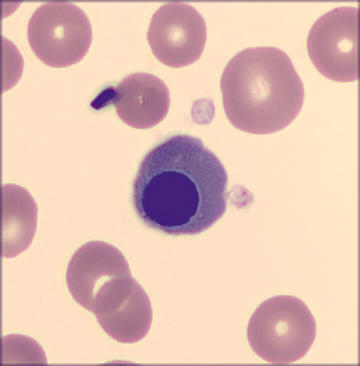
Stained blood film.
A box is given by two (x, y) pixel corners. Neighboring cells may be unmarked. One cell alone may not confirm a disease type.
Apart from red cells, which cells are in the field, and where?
Erythroblast: (130, 134)-(228, 237)